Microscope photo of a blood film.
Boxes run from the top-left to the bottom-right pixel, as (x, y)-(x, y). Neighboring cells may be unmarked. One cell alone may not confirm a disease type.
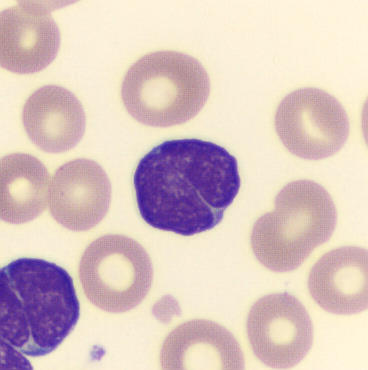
(0, 236)-(96, 344): lysed cell
(130, 134)-(243, 238): mantle cell lymphoma cell